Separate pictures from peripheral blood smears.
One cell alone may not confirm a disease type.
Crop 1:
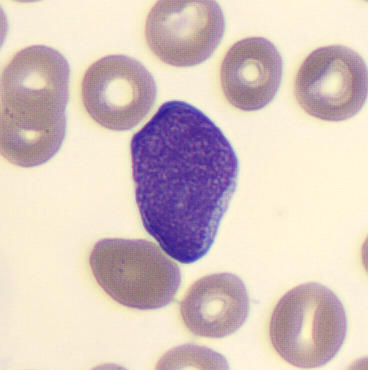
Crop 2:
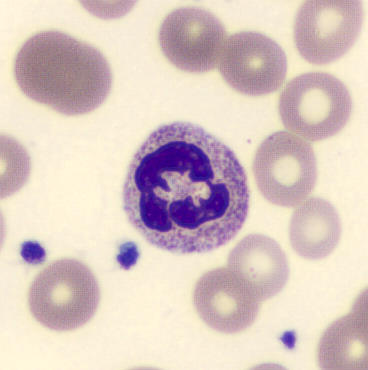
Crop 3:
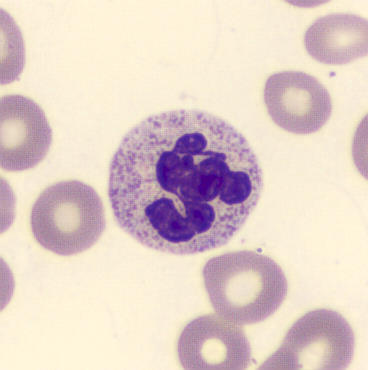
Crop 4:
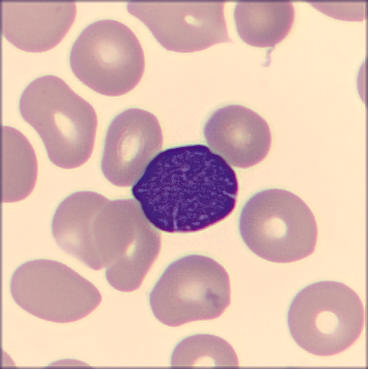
Crop 1: myeloblast
Crop 2: neutrophil
Crop 3: neutrophil
Crop 4: follicular lymphoma cell